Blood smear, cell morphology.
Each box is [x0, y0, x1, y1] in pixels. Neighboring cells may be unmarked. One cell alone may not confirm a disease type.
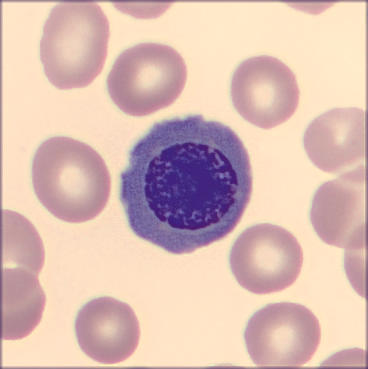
Erythroblast: [118, 112, 254, 255]